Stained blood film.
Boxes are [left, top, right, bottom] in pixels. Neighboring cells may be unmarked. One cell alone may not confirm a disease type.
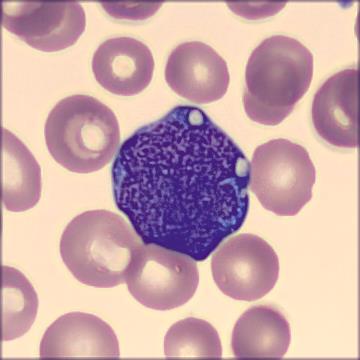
Lymphoblast: [109, 105, 252, 261]